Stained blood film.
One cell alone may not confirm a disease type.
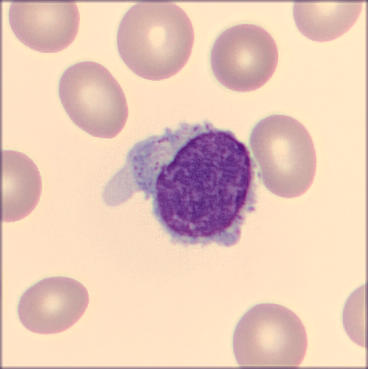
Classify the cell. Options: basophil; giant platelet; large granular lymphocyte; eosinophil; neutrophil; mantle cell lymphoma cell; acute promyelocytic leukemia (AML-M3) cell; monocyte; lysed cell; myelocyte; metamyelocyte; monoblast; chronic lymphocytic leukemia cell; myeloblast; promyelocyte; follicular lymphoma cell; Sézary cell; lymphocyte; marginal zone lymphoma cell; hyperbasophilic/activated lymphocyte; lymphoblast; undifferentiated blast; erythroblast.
This is a large granular lymphocyte.